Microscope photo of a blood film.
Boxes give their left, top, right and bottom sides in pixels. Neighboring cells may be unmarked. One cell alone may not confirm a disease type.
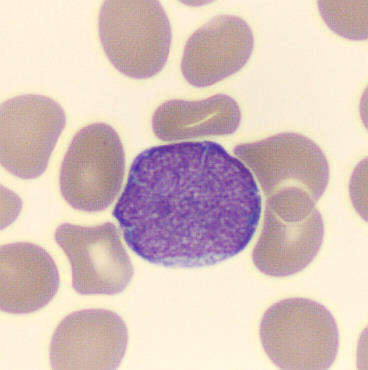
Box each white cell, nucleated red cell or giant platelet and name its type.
Undifferentiated blast: left=112, top=138, right=264, bottom=271